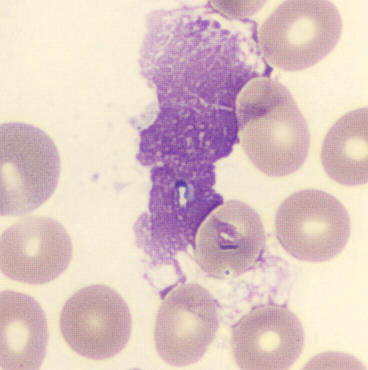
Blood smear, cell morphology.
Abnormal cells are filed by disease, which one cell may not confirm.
This is a lysed cell.